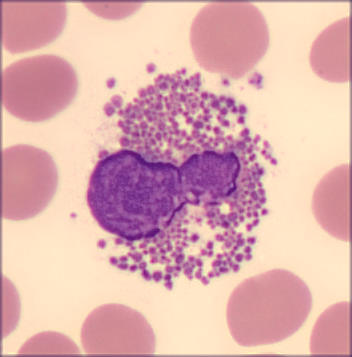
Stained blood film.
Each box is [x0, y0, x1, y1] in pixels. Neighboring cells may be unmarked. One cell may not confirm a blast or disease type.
Eosinophil: [87, 67, 268, 286]